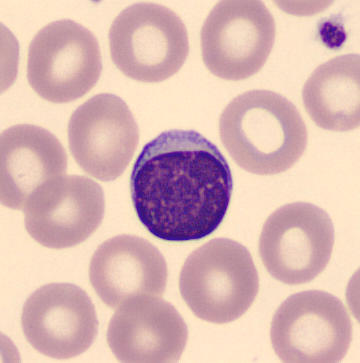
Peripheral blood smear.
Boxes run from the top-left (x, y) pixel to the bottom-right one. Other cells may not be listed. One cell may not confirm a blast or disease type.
Chronic lymphocytic leukemia cell: (128, 125) to (234, 244)